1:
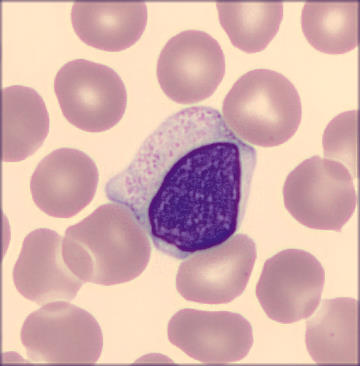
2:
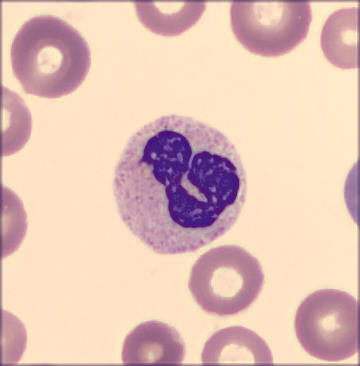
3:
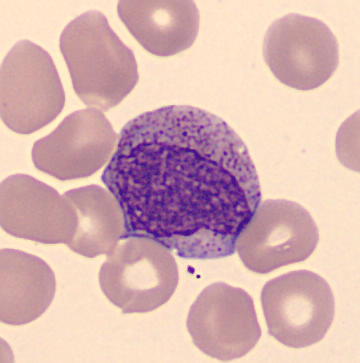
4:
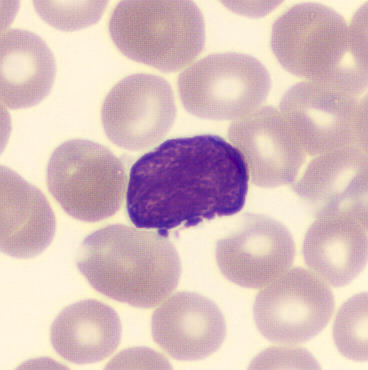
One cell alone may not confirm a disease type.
Stained blood films; one typed cell per picture, not always from one patient.
1: large granular lymphocyte
2: neutrophil
3: myelocyte
4: follicular lymphoma cell